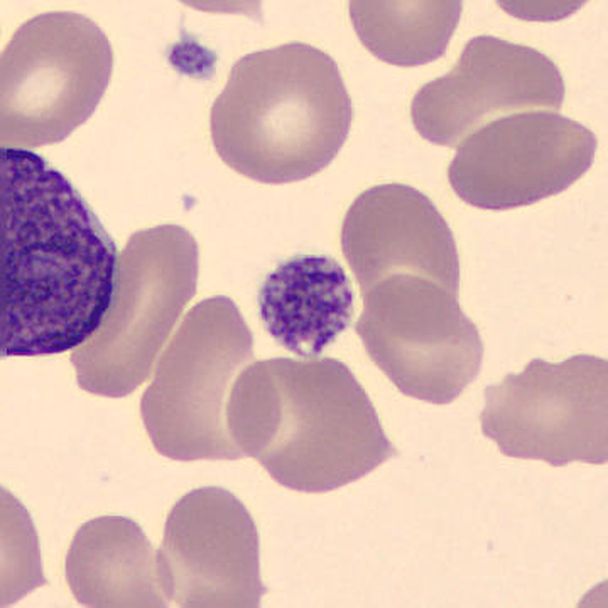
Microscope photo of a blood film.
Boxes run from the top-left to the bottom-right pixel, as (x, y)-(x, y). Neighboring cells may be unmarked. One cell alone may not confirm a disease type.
Giant platelet: (256, 255)-(357, 358)